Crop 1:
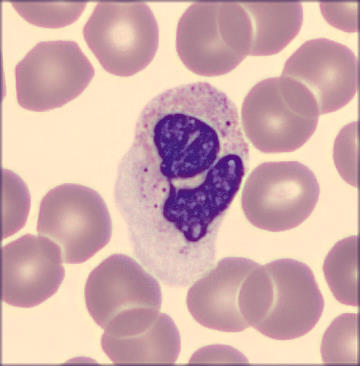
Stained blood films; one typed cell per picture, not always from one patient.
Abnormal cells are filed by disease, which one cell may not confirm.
Neutrophil.
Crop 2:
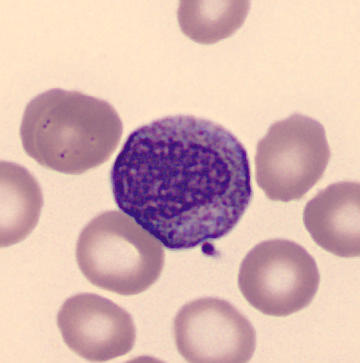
Myelocyte.
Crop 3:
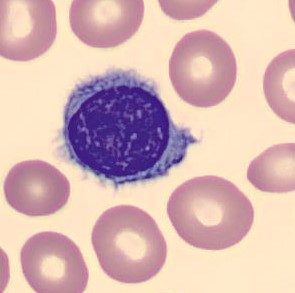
Mantle cell lymphoma cell.
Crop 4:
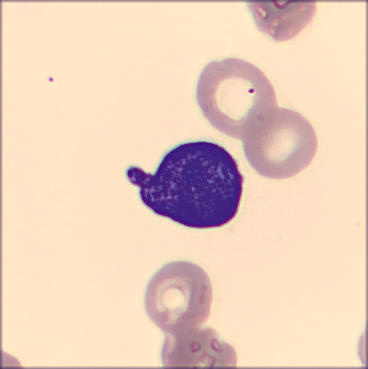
Lymphoblast.